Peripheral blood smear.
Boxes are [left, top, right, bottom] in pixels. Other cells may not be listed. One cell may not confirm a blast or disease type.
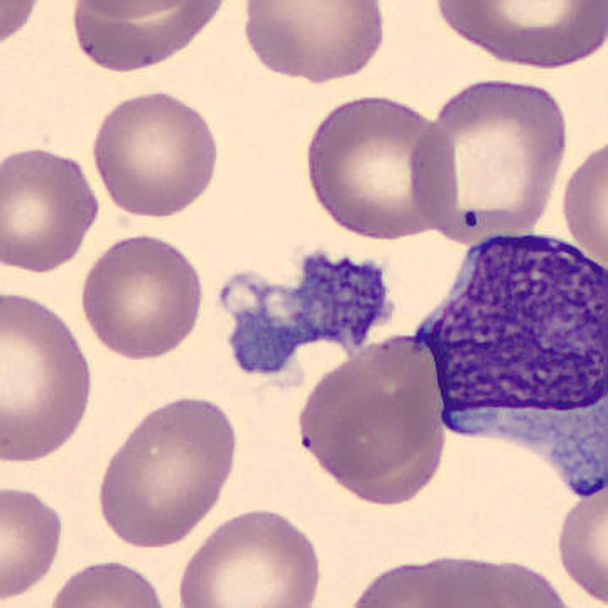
[415, 230, 608, 500]: lymphocyte